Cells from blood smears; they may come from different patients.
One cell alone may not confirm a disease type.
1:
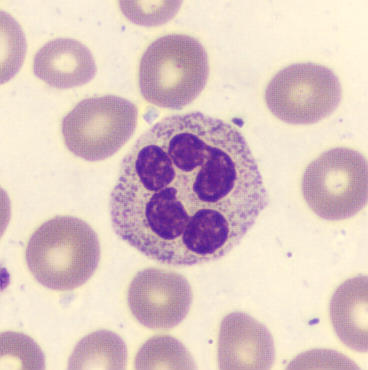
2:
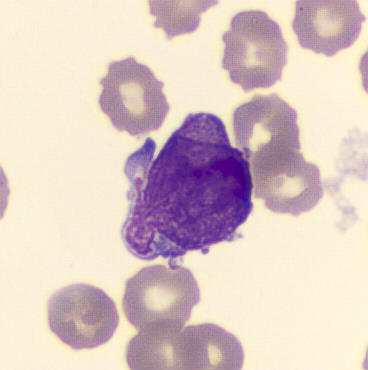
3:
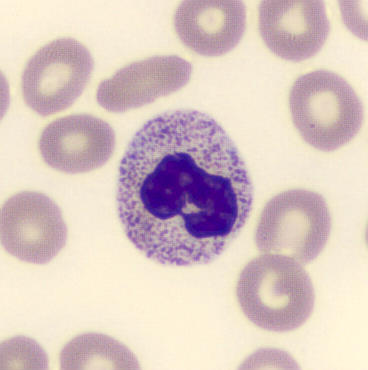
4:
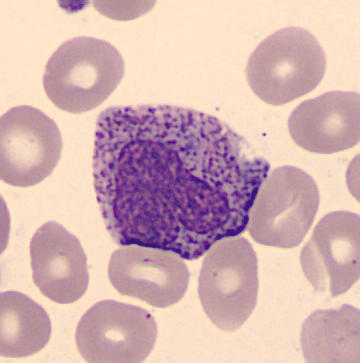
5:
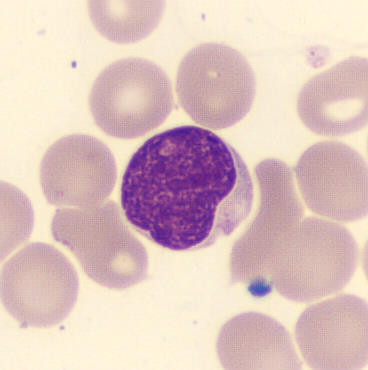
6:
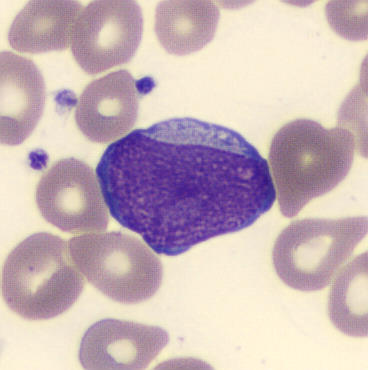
1: neutrophil
2: acute promyelocytic leukemia (AML-M3) cell
3: neutrophil
4: metamyelocyte
5: myeloblast
6: myeloblast